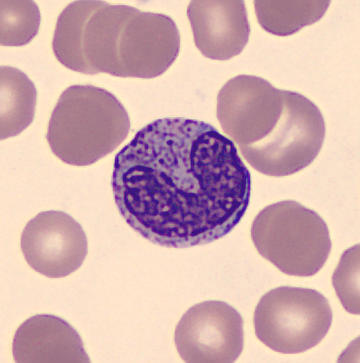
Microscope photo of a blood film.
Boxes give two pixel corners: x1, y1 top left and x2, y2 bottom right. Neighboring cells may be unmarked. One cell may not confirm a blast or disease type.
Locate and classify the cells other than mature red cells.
Metamyelocyte: x1=108 y1=115 x2=252 y2=253